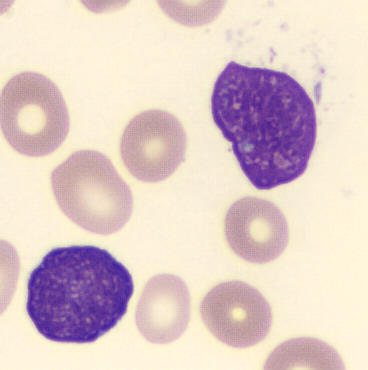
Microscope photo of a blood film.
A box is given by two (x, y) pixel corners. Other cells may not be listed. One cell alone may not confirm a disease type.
(23, 243)-(135, 345): mantle cell lymphoma cell
(207, 60)-(319, 190): lysed cell